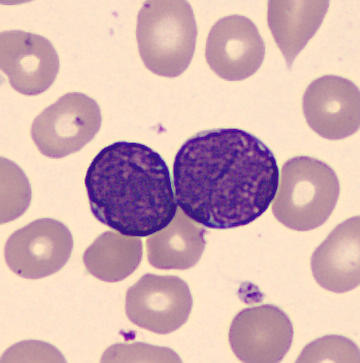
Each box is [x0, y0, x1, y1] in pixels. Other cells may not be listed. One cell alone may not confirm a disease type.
Blood smear, cell morphology.
Lymphoblast: [83, 139, 175, 236]
Lymphoblast: [170, 124, 279, 230]